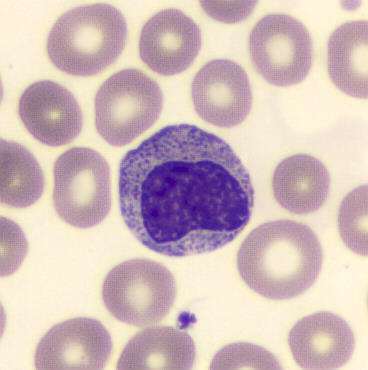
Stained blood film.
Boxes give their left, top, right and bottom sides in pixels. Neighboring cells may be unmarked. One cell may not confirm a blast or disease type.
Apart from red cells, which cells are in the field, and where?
Metamyelocyte: left=114, top=121, right=257, bottom=260